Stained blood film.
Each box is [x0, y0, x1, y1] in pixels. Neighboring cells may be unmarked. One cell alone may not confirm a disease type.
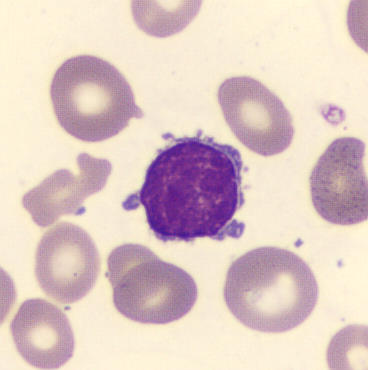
[140, 132, 245, 244]: lymphocyte